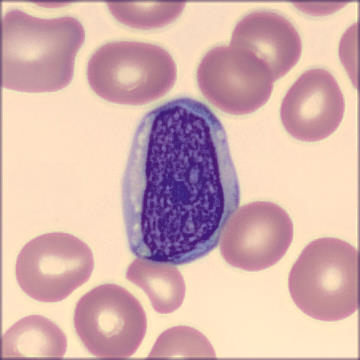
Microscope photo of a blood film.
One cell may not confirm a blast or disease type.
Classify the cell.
Undifferentiated blast.